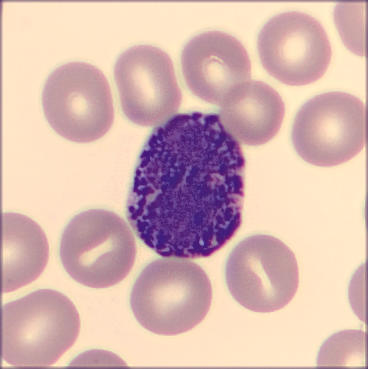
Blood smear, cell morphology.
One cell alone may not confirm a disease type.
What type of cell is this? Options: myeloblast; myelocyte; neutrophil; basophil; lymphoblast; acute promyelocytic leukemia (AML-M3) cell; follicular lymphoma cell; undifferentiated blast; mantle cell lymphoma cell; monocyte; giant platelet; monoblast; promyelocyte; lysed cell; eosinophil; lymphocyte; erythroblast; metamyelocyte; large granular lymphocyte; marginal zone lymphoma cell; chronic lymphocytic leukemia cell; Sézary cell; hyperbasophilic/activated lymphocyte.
This is a basophil.